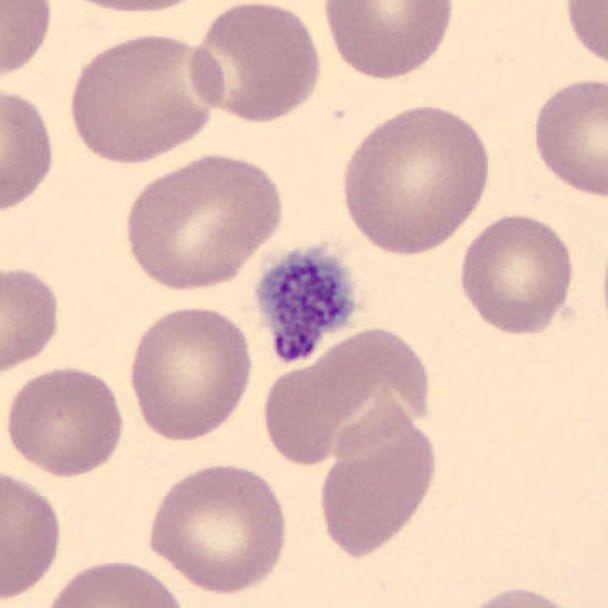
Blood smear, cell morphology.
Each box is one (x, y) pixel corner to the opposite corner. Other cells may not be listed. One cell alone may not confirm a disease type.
Giant platelet: (237, 244) to (349, 364)